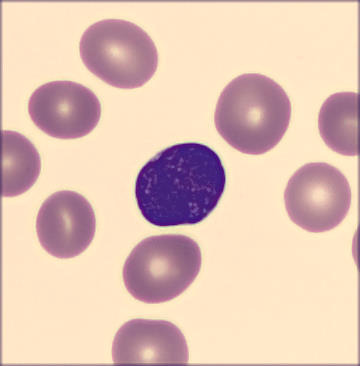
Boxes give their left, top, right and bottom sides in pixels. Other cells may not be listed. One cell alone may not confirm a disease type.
Blood smear, cell morphology.
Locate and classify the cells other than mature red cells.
Follicular lymphoma cell: left=132, top=139, right=226, bottom=228